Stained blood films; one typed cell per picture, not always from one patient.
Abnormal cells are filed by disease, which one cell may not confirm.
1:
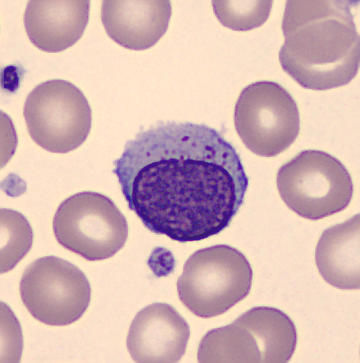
Large granular lymphocyte.
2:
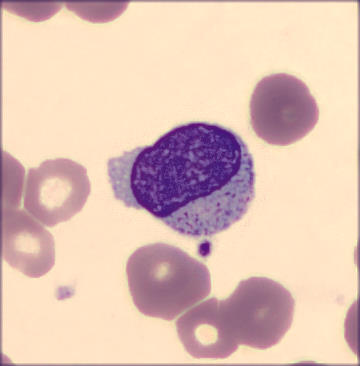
Large granular lymphocyte.
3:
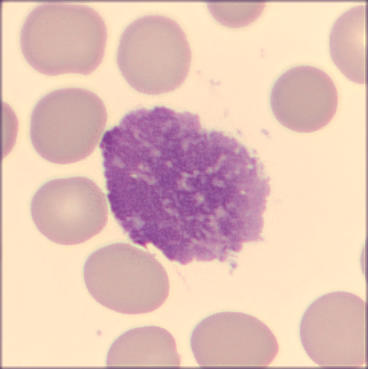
Lysed cell.
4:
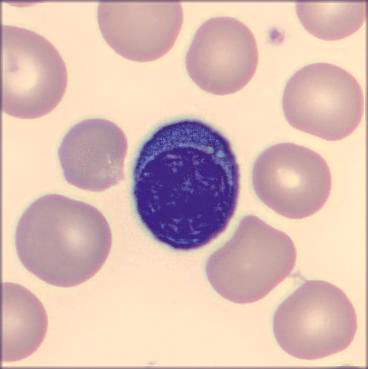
Erythroblast.
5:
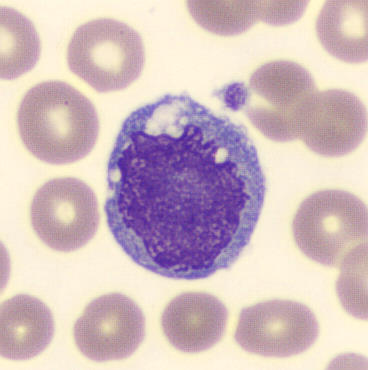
Monocyte.
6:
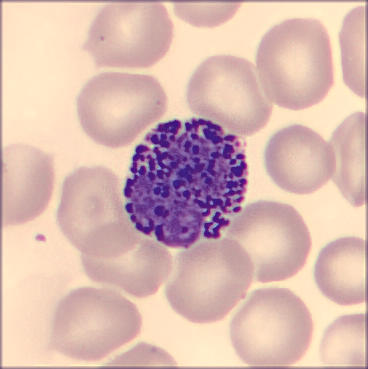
Basophil.
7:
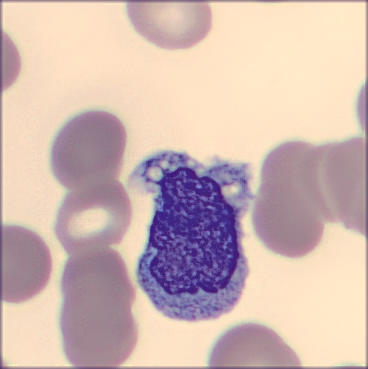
Monocyte.
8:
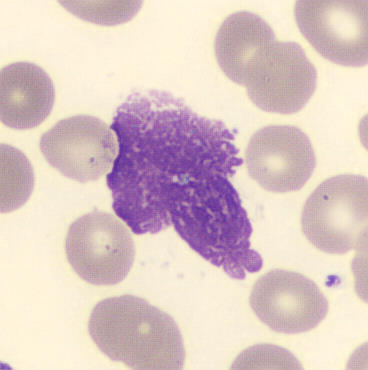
Lysed cell.